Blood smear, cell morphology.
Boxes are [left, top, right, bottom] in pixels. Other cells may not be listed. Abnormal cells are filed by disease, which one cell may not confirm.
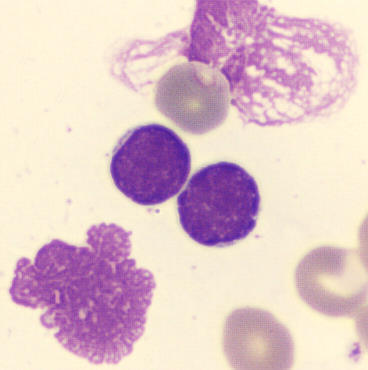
4 cells are marked: lysed cell (2) and follicular lymphoma cell (2).
[5, 224, 162, 360]: lysed cell
[99, 4, 356, 120]: lysed cell
[106, 120, 192, 206]: follicular lymphoma cell
[176, 158, 263, 250]: follicular lymphoma cell